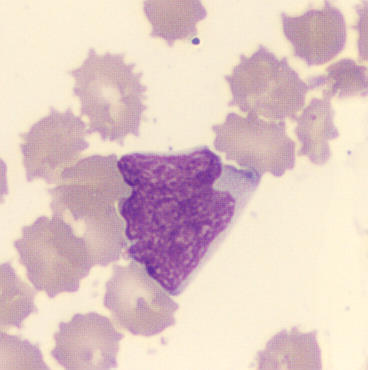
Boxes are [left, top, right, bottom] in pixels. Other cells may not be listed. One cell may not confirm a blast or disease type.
Blood smear, cell morphology.
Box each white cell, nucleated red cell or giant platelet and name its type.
Undifferentiated blast: [116, 144, 263, 297]